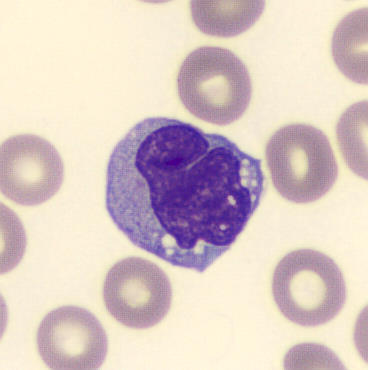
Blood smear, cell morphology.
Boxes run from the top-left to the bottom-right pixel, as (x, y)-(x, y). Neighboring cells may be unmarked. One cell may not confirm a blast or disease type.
(100, 115)-(265, 274): monocyte